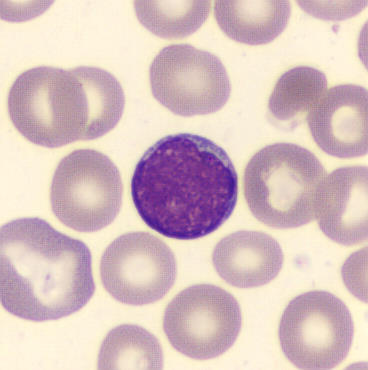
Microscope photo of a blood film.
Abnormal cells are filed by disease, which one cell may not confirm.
Cell type: mantle cell lymphoma cell.